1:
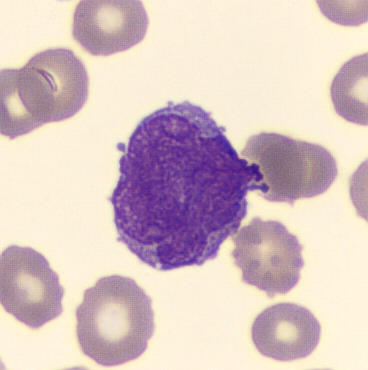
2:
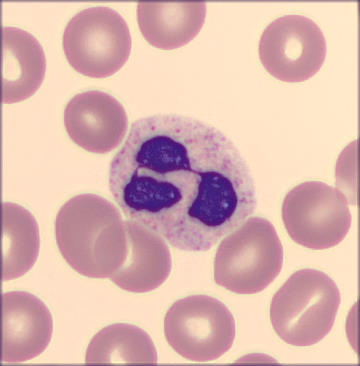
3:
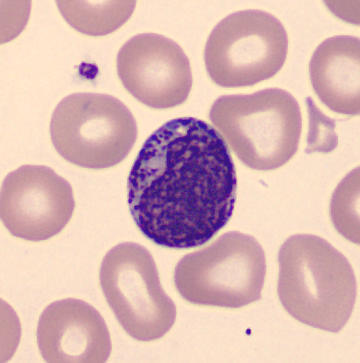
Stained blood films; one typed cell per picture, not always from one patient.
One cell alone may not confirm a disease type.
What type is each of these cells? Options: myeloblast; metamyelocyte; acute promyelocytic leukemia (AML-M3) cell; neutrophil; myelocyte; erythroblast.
1: acute promyelocytic leukemia (AML-M3) cell
2: neutrophil
3: myelocyte